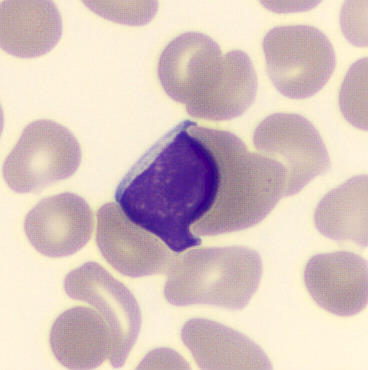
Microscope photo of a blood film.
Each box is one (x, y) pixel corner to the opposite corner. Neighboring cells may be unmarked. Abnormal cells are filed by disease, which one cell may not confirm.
Lymphocyte: (113, 118) to (262, 251)